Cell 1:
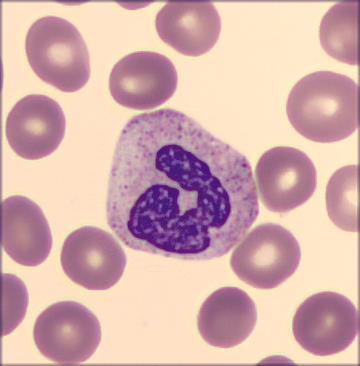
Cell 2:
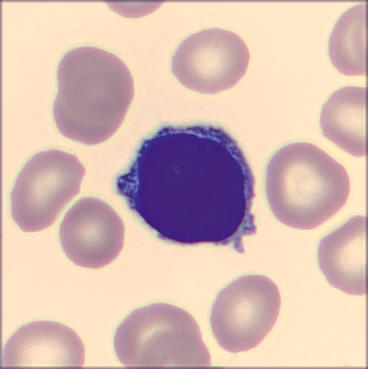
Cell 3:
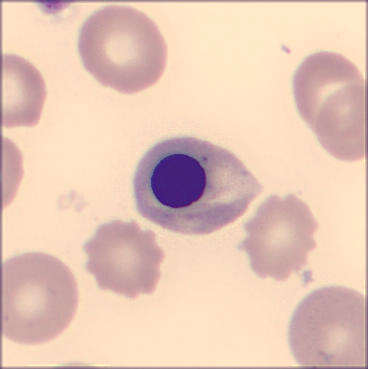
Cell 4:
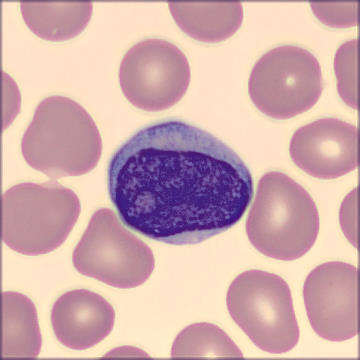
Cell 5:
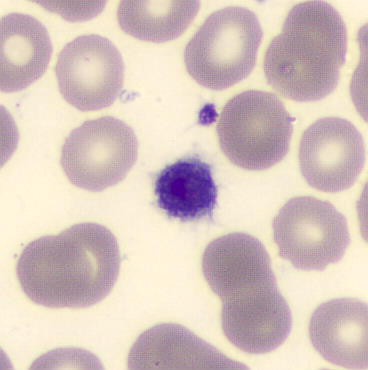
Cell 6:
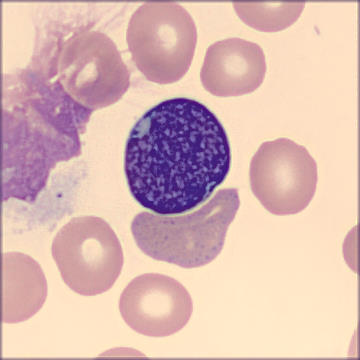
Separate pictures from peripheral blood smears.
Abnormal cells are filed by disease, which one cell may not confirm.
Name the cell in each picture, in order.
Cell 1: neutrophil
Cell 2: Sézary cell
Cell 3: erythroblast
Cell 4: chronic lymphocytic leukemia cell
Cell 5: giant platelet
Cell 6: undifferentiated blast